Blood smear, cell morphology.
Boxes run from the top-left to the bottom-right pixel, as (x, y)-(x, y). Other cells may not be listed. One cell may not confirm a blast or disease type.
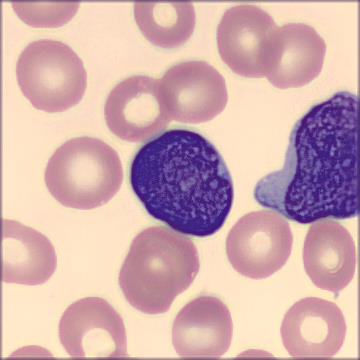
Undifferentiated blast: (128, 126)-(236, 238)
Undifferentiated blast: (256, 88)-(359, 223)